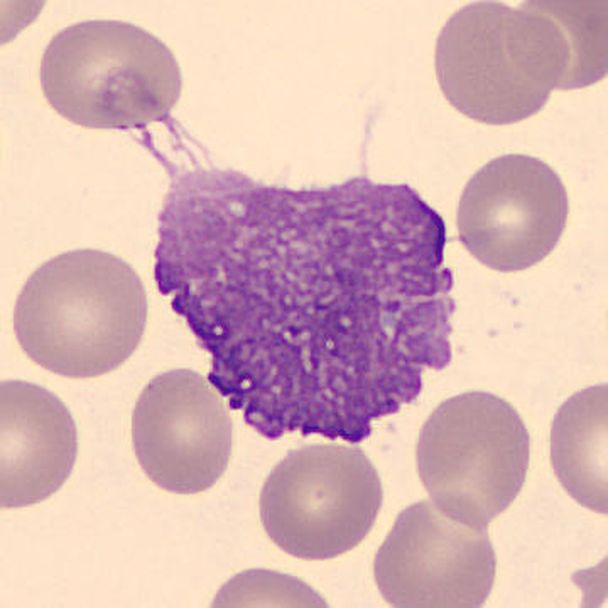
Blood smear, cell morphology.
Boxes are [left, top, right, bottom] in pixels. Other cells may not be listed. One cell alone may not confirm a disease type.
Lysed cell: [150, 168, 458, 448]